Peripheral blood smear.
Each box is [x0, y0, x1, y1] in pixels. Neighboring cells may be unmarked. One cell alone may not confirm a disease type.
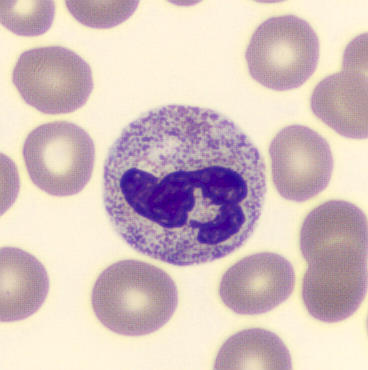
[99, 101, 270, 269]: neutrophil